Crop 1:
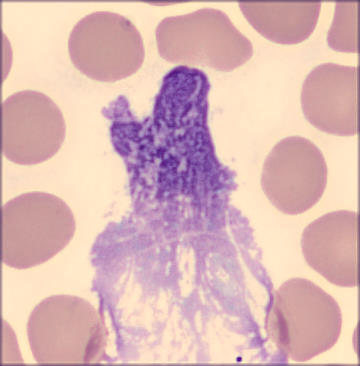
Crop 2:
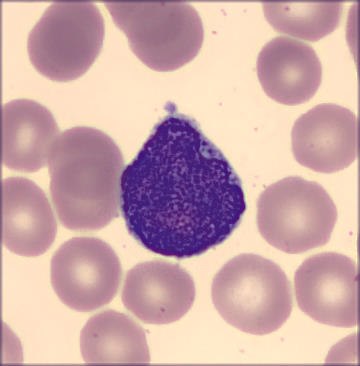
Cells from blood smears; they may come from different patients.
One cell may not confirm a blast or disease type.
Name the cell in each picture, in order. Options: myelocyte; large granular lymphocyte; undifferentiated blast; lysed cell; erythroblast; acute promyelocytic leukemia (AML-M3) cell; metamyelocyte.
Crop 1: lysed cell
Crop 2: acute promyelocytic leukemia (AML-M3) cell